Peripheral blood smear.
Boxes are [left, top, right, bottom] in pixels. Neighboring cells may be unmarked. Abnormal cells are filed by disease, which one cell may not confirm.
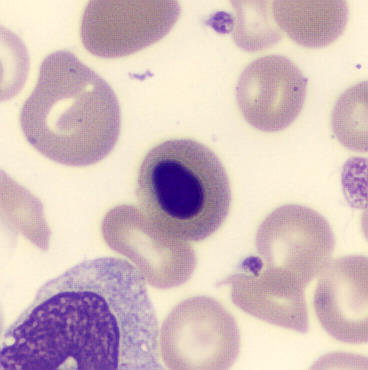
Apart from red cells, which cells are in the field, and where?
Erythroblast: [135, 138, 233, 241]